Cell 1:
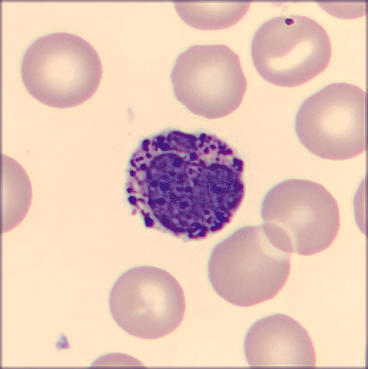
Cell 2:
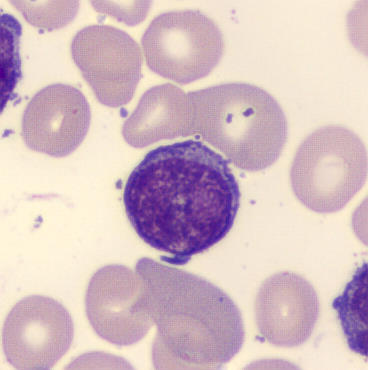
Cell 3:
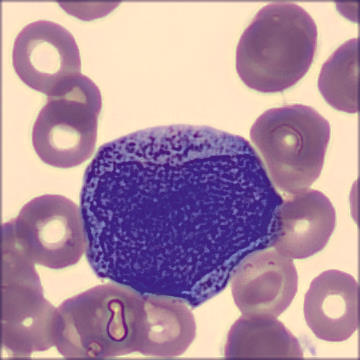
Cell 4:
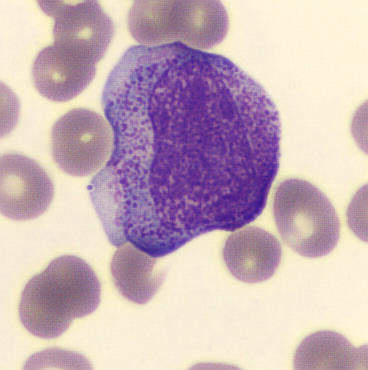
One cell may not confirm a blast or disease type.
Separate pictures from peripheral blood smears.
Cell 1: basophil
Cell 2: lymphoblast
Cell 3: acute promyelocytic leukemia (AML-M3) cell
Cell 4: promyelocyte